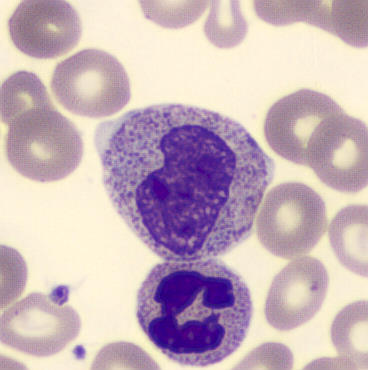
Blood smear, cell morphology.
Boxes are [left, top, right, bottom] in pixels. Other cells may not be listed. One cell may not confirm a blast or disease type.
Myelocyte: [95, 96, 273, 264]
Neutrophil: [135, 249, 255, 369]